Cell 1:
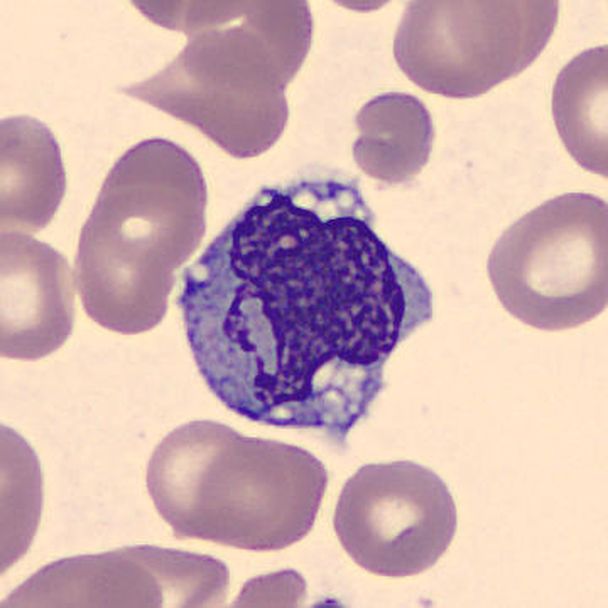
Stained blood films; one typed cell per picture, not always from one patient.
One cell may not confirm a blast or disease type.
Monocyte.
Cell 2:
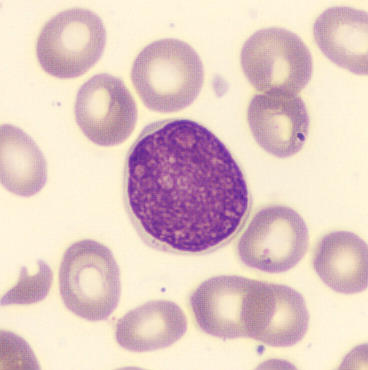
Lymphoblast.
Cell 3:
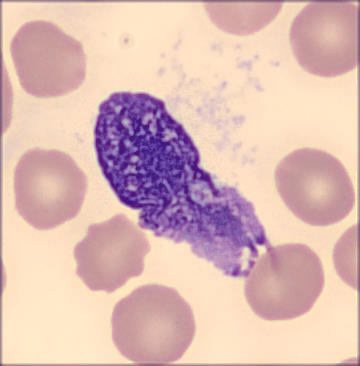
Lysed cell.
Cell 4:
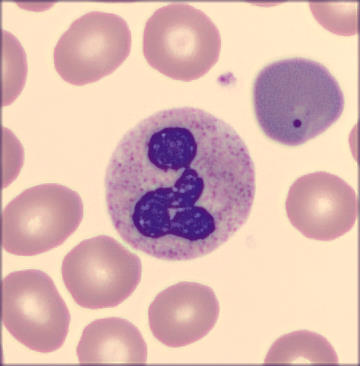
Neutrophil.
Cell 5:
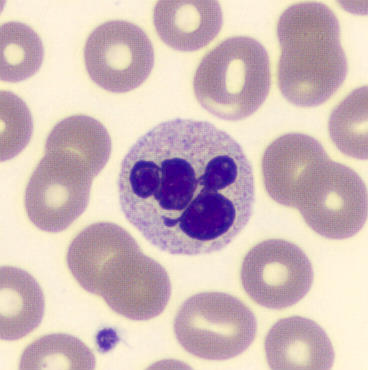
Neutrophil.
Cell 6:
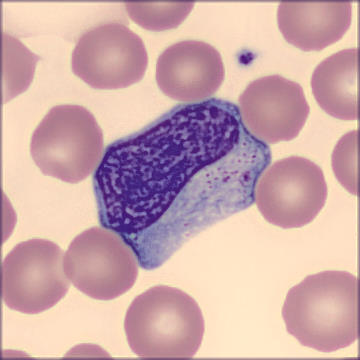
Hyperbasophilic/activated lymphocyte.